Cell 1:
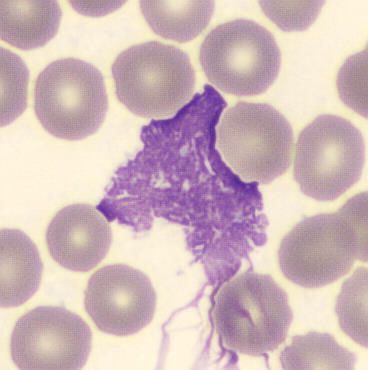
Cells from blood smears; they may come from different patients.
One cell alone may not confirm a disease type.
Lysed cell.
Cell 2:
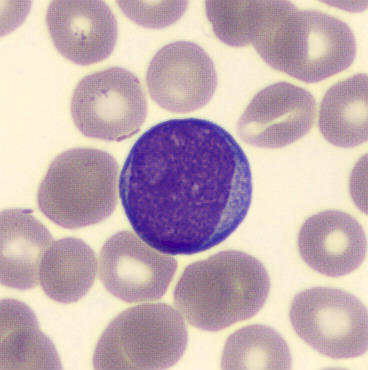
Myeloblast.
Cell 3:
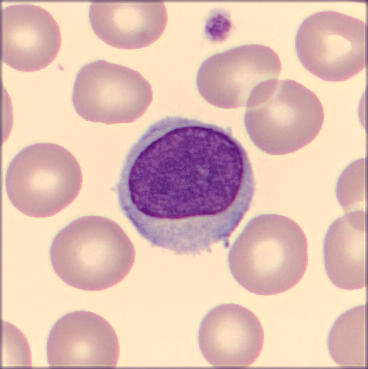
Lymphocyte.
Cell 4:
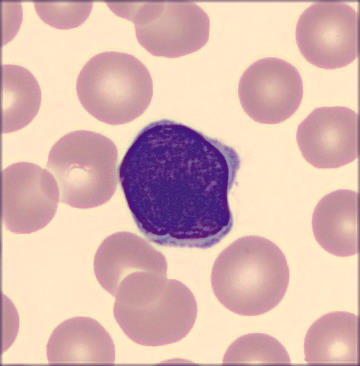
Sézary cell.
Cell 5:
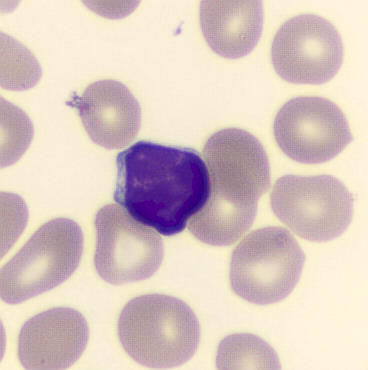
Chronic lymphocytic leukemia cell.
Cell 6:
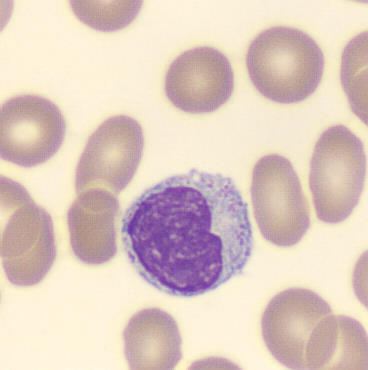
Large granular lymphocyte.
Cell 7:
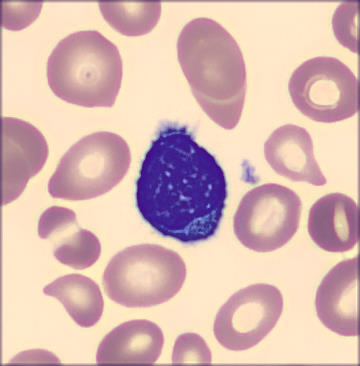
Lymphocyte.
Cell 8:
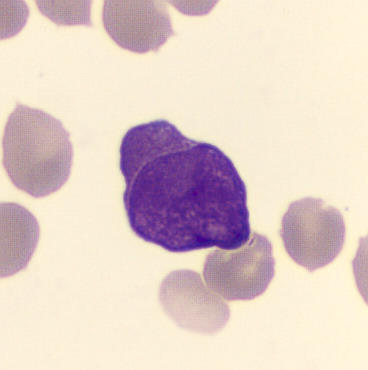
Acute promyelocytic leukemia (AML-M3) cell.